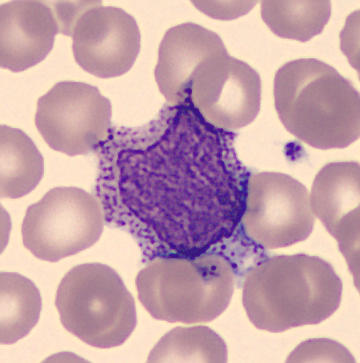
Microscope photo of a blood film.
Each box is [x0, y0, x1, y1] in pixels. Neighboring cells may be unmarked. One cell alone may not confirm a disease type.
Myelocyte: [94, 84, 255, 278]